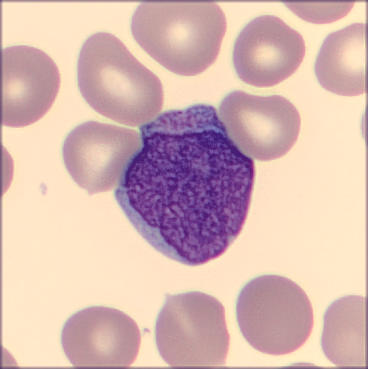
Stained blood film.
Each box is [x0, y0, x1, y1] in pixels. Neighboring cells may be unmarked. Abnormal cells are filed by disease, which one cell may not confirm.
Myeloblast: [115, 103, 256, 267]